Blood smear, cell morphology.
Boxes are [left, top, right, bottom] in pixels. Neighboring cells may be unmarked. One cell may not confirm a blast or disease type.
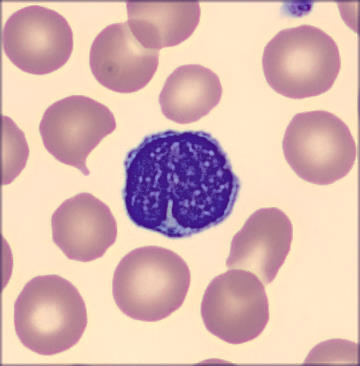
Follicular lymphoma cell: [120, 127, 240, 239]